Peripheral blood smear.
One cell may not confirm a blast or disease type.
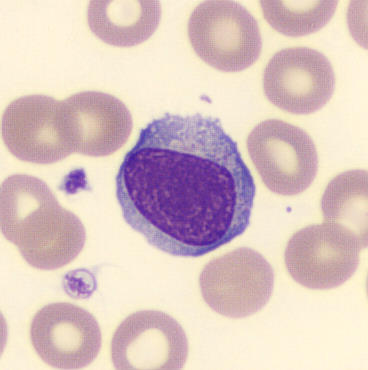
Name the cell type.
The cell is a hyperbasophilic/activated lymphocyte.